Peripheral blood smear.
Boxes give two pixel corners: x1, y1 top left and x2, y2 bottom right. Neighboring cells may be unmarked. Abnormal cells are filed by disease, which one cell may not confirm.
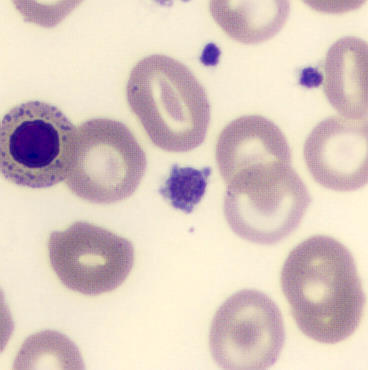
Giant platelet: x1=153 y1=146 x2=233 y2=238